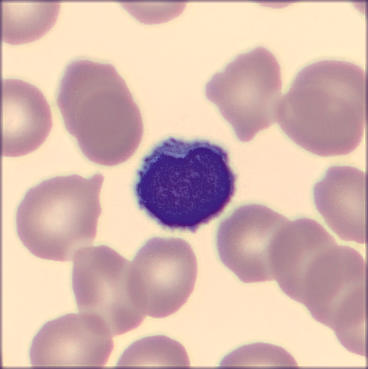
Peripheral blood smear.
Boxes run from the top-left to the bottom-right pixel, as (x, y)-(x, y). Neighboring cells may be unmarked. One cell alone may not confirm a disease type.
Lymphocyte: (134, 133)-(236, 230)